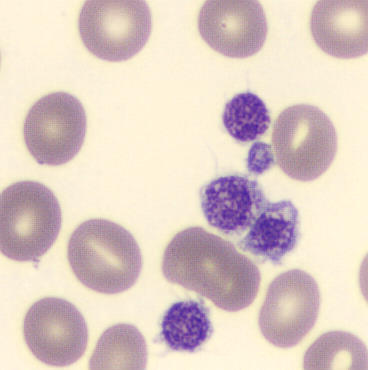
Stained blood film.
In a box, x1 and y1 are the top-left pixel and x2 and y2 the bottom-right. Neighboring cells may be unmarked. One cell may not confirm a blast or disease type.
Giant platelet: x1=186 y1=173 x2=253 y2=230
Giant platelet: x1=210 y1=68 x2=269 y2=135